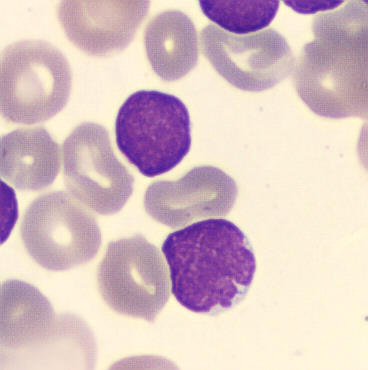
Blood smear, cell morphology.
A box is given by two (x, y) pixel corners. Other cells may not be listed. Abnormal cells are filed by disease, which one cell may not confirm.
(112, 87)-(195, 176): follicular lymphoma cell
(162, 214)-(260, 316): follicular lymphoma cell